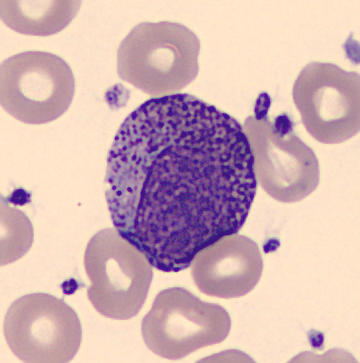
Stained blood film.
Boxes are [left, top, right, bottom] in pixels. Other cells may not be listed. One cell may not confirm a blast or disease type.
Promyelocyte: [102, 90, 258, 273]